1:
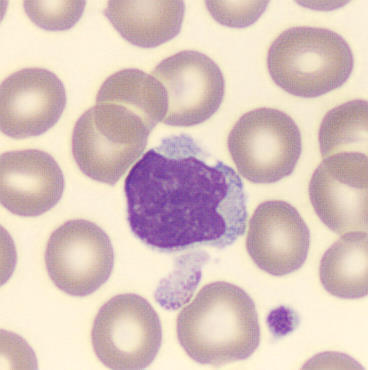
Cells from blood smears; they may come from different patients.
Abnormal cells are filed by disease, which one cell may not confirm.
Large granular lymphocyte.
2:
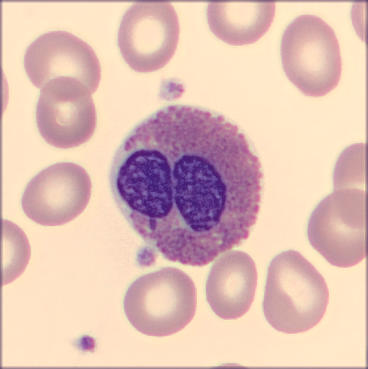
Eosinophil.
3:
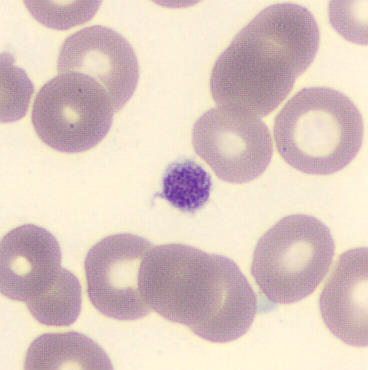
Giant platelet.
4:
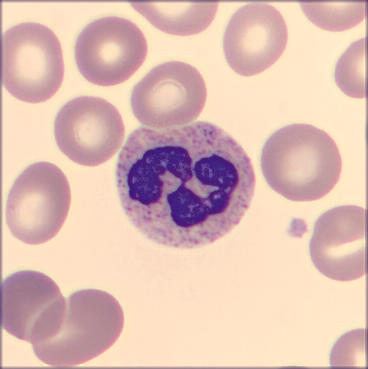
Neutrophil.
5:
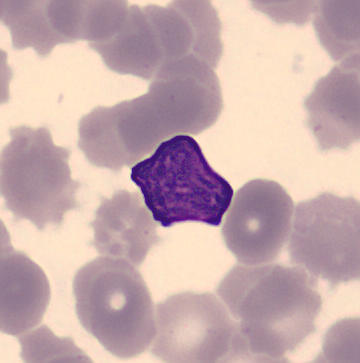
Follicular lymphoma cell.
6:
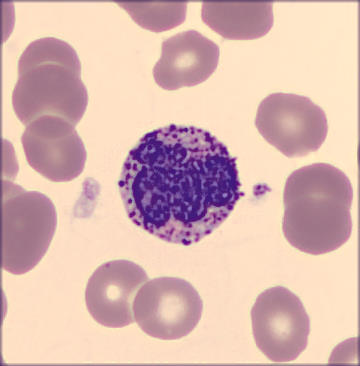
Basophil.
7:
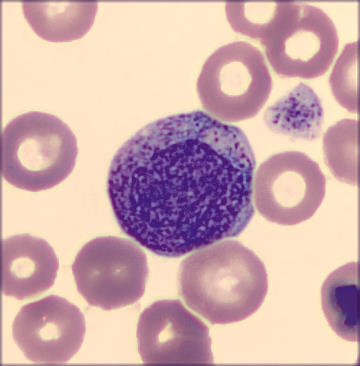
Myelocyte.
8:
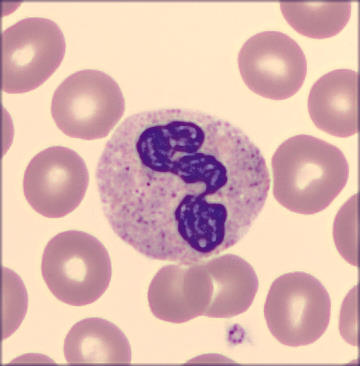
Neutrophil.